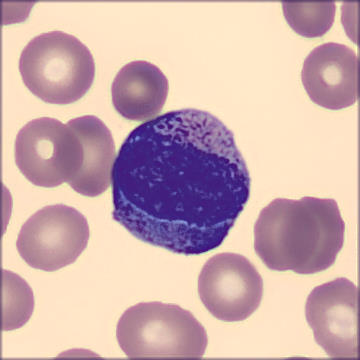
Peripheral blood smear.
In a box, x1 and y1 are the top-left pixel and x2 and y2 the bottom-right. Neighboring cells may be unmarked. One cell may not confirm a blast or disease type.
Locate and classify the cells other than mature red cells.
Acute promyelocytic leukemia (AML-M3) cell: x1=110 y1=107 x2=253 y2=257